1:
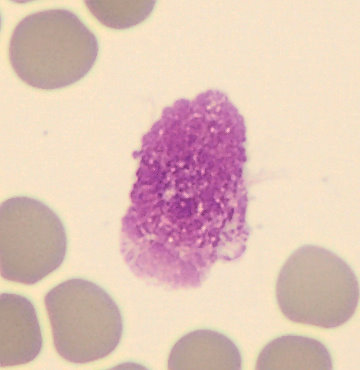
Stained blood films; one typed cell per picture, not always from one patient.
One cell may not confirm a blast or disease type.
Lysed cell.
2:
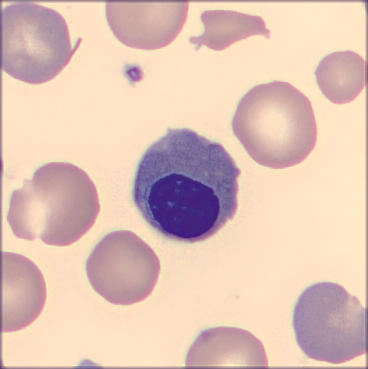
Erythroblast.
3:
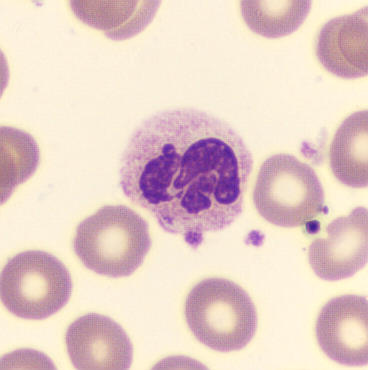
Neutrophil.